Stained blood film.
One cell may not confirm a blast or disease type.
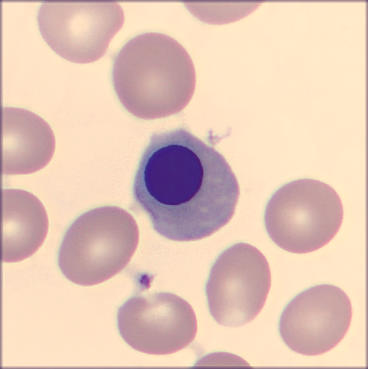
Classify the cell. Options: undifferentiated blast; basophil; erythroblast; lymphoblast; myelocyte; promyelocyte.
This is an erythroblast.